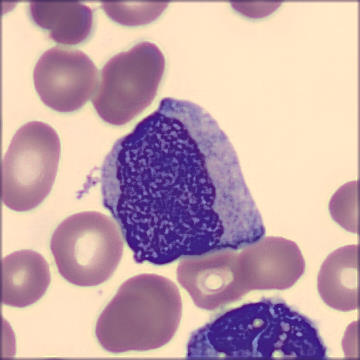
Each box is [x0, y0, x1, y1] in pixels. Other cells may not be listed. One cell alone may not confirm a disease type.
Stained blood film.
Acute promyelocytic leukemia (AML-M3) cell: [98, 97, 265, 269]